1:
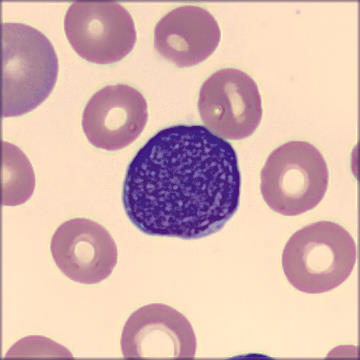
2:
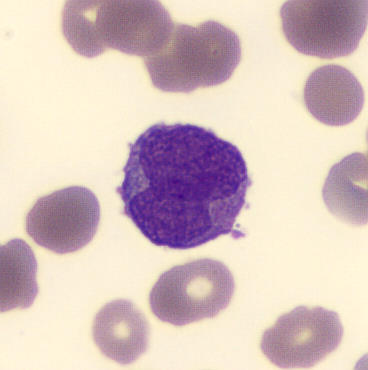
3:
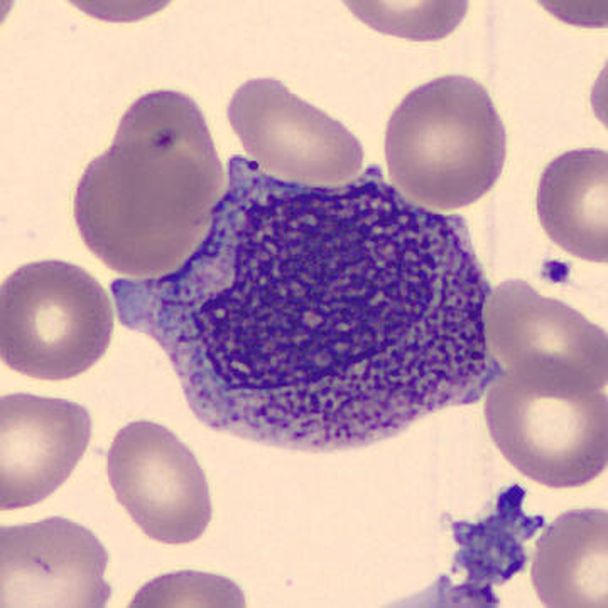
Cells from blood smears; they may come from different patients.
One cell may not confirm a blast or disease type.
1: lymphoblast
2: acute promyelocytic leukemia (AML-M3) cell
3: promyelocyte